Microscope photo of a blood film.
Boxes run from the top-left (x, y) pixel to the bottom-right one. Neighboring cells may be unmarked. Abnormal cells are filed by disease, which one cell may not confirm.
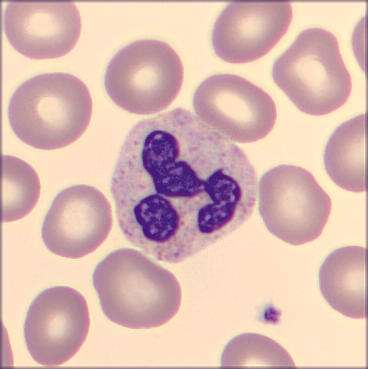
Neutrophil: (107, 108) to (257, 265)